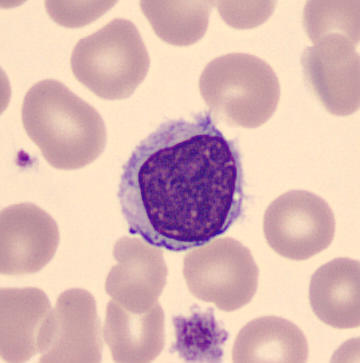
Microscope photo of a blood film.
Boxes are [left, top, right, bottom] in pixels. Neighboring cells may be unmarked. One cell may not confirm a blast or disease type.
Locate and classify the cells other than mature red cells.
Marginal zone lymphoma cell: [116, 115, 245, 252]